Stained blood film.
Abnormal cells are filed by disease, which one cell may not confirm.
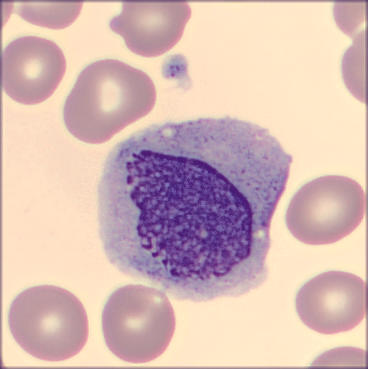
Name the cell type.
Monocyte.